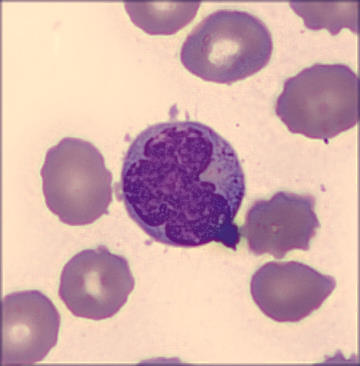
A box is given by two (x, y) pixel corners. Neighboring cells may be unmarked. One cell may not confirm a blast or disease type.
Stained blood film.
(118, 118)-(247, 250): acute promyelocytic leukemia (AML-M3) cell